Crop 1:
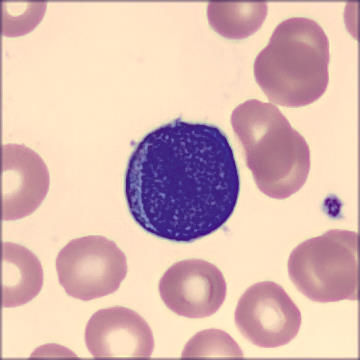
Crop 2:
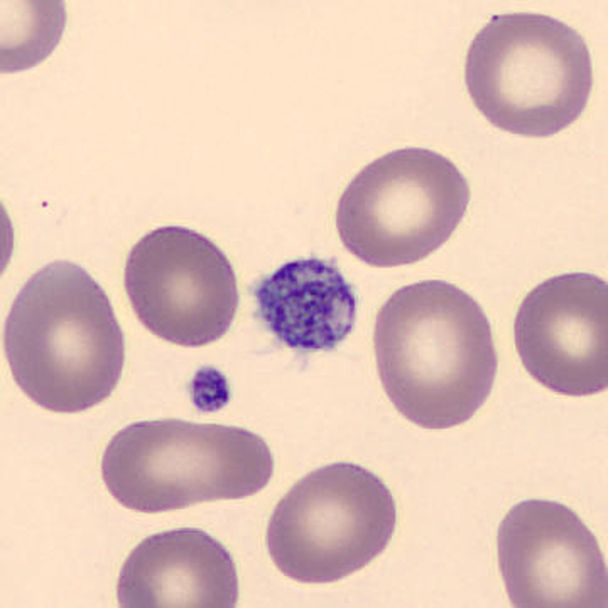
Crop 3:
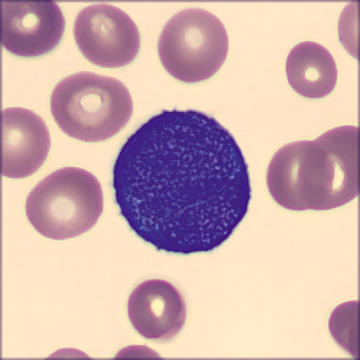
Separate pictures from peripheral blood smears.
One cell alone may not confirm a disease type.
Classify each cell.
Crop 1: acute promyelocytic leukemia (AML-M3) cell
Crop 2: giant platelet
Crop 3: acute promyelocytic leukemia (AML-M3) cell